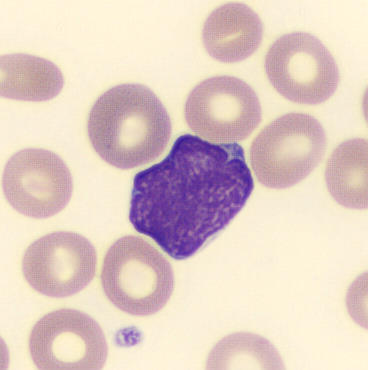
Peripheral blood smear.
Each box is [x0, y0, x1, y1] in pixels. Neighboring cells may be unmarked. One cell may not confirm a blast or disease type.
Mantle cell lymphoma cell: [126, 131, 254, 261]